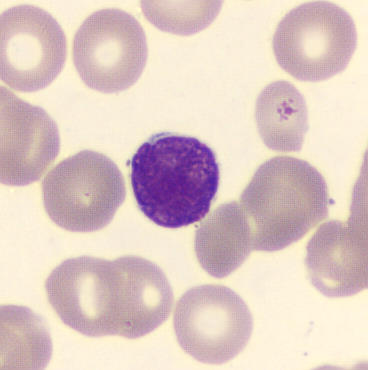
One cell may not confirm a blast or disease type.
Peripheral blood smear.
Sézary cell.